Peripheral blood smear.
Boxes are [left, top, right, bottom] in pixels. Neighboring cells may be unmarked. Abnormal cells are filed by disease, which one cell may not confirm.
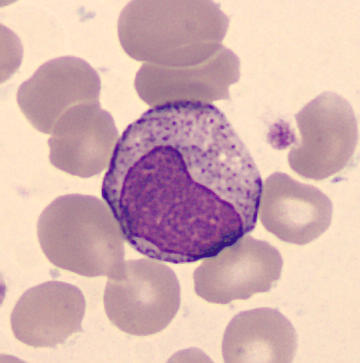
Myelocyte: [100, 100, 262, 265]